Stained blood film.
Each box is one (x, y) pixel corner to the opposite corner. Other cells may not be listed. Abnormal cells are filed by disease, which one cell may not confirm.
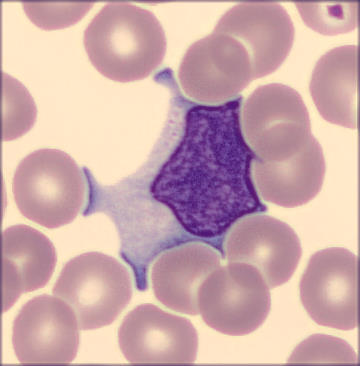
(73, 76) to (284, 273): hyperbasophilic/activated lymphocyte